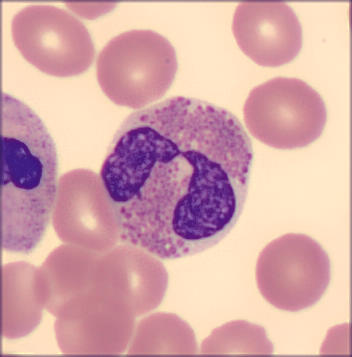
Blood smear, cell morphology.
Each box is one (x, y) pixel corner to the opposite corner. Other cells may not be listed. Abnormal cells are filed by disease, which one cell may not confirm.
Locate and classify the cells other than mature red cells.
Eosinophil: (0, 94) to (58, 254)
Eosinophil: (99, 94) to (254, 260)